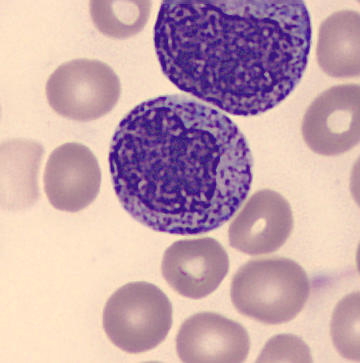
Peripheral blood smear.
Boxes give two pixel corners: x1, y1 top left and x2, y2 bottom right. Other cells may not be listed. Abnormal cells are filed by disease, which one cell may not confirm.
x1=105 y1=94 x2=254 y2=238: myelocyte
x1=155 y1=0 x2=290 y2=108: promyelocyte